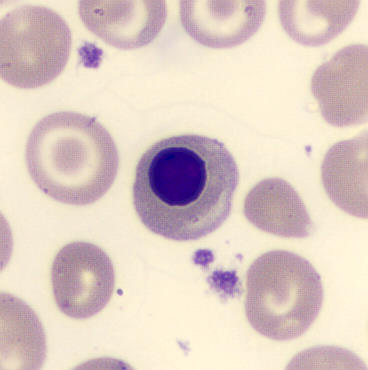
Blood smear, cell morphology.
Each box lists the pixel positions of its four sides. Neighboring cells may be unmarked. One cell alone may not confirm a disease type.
Erythroblast: left=131, top=132, right=239, bottom=242